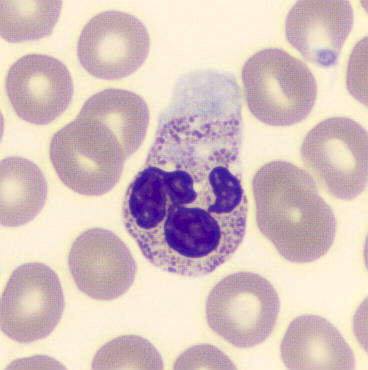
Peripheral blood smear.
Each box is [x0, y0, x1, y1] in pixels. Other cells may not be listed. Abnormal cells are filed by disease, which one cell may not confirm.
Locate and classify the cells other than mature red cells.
Neutrophil: [124, 68, 251, 282]